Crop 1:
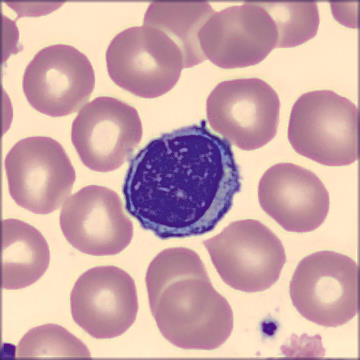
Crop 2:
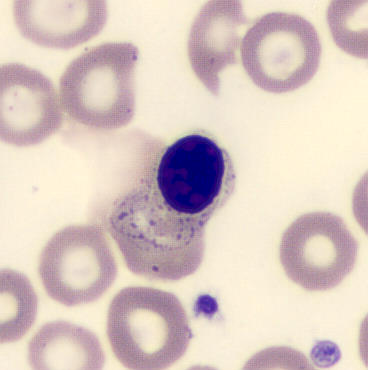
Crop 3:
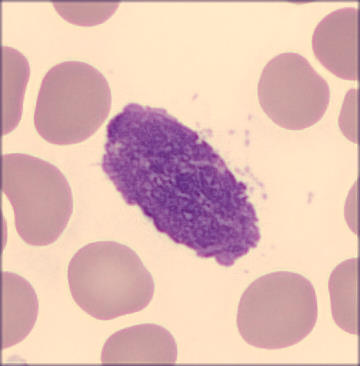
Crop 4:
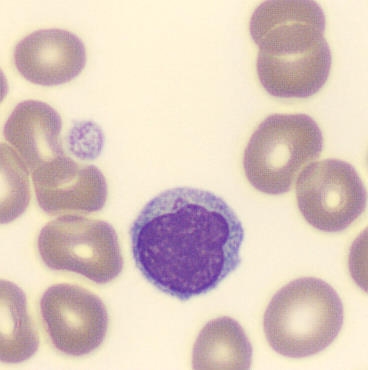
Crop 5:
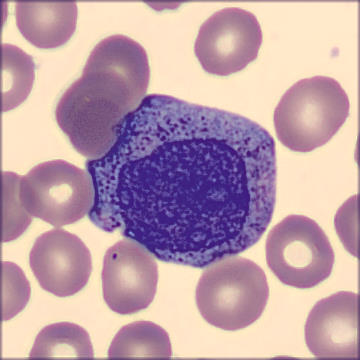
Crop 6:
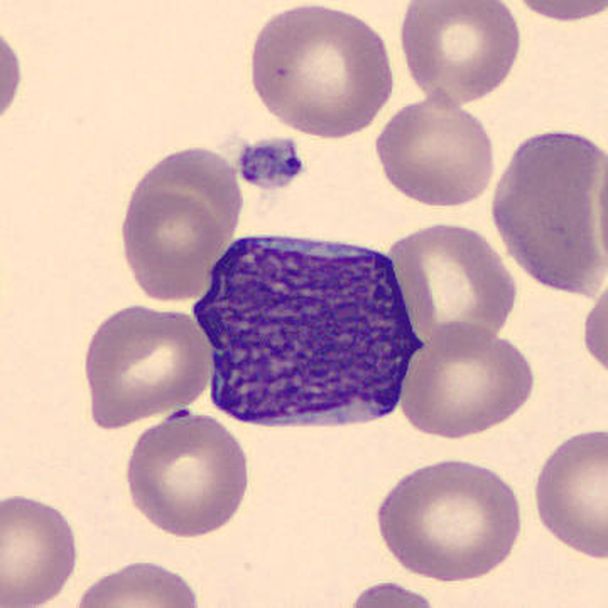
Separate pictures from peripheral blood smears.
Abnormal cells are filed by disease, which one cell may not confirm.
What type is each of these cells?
Crop 1: chronic lymphocytic leukemia cell
Crop 2: erythroblast
Crop 3: lysed cell
Crop 4: large granular lymphocyte
Crop 5: acute promyelocytic leukemia (AML-M3) cell
Crop 6: myeloblast